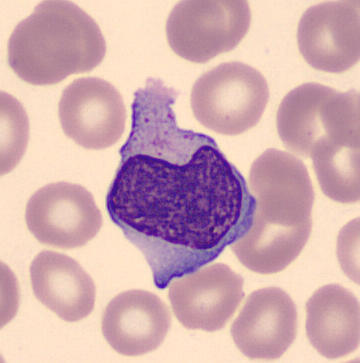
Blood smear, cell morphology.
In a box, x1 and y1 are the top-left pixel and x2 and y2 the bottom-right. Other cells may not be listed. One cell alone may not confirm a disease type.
Hyperbasophilic/activated lymphocyte: x1=103 y1=125 x2=255 y2=287